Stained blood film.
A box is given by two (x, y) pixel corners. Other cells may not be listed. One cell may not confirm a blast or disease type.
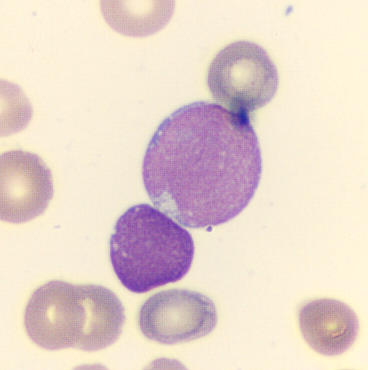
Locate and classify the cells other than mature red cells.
Lymphoblast: (93, 202)-(190, 279)
Lymphoblast: (141, 99)-(264, 228)